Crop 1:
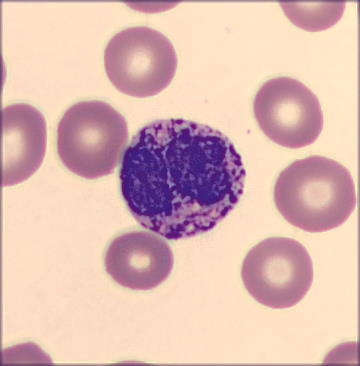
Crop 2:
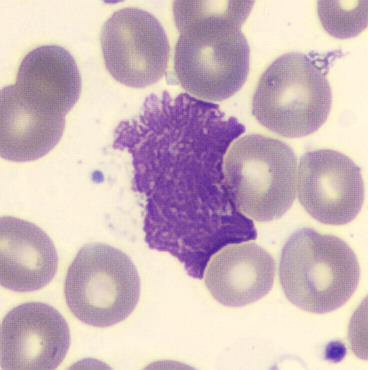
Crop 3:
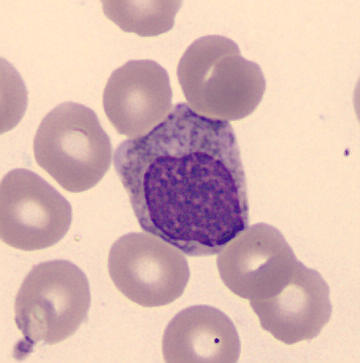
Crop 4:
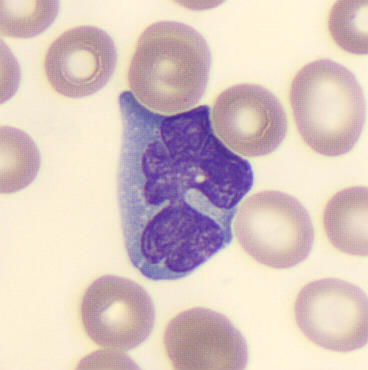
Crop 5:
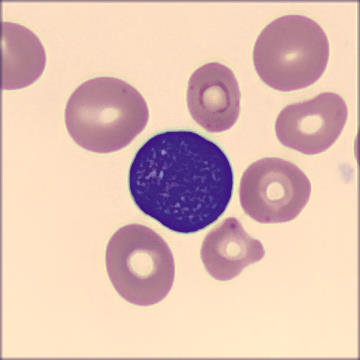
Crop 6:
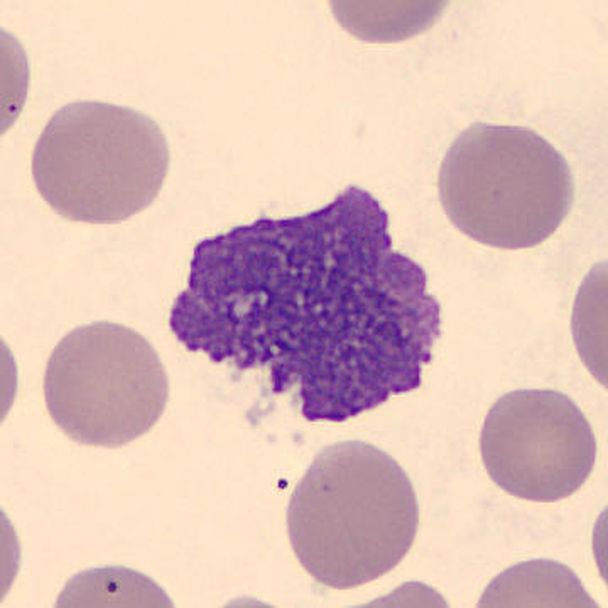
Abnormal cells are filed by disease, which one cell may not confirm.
Cells from blood smears; they may come from different patients.
Crop 1: basophil
Crop 2: lysed cell
Crop 3: myelocyte
Crop 4: hyperbasophilic/activated lymphocyte
Crop 5: lymphoblast
Crop 6: lysed cell